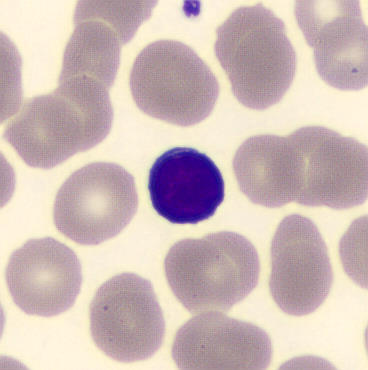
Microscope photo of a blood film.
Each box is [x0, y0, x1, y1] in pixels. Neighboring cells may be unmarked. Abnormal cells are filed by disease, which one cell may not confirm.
Chronic lymphocytic leukemia cell: [147, 142, 225, 224]